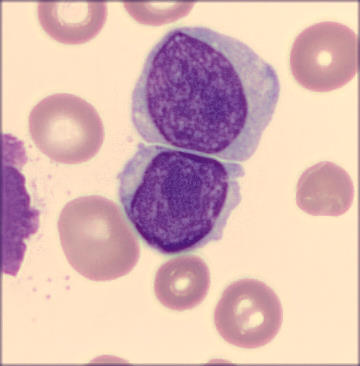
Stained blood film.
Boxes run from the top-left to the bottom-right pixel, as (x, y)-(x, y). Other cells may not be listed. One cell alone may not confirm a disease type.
Chronic lymphocytic leukemia cell: (117, 143)-(241, 255)
Chronic lymphocytic leukemia cell: (129, 25)-(279, 164)